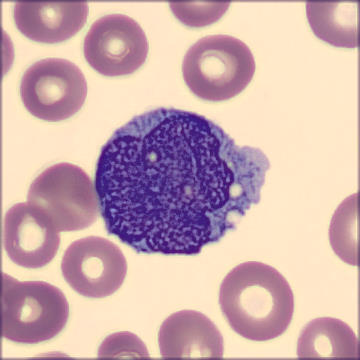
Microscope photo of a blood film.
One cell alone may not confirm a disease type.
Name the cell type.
The cell is an acute promyelocytic leukemia (AML-M3) cell.